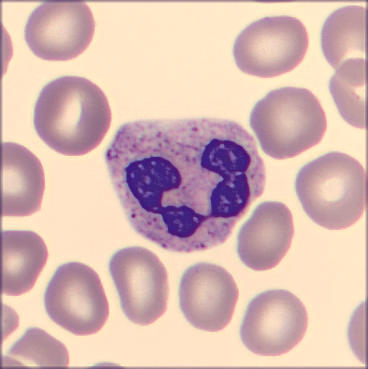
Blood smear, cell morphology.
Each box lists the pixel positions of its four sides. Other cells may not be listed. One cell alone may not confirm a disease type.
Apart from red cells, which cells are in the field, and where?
Neutrophil: left=104, top=115, right=266, bottom=255